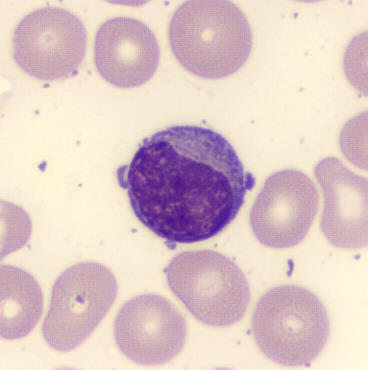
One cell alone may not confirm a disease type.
Blood smear, cell morphology.
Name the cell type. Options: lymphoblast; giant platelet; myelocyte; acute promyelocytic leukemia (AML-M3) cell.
Lymphoblast.